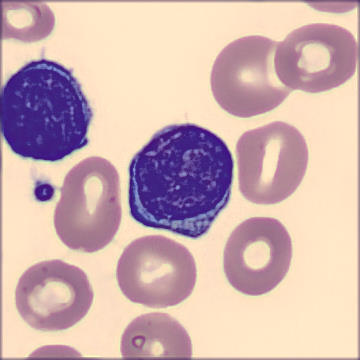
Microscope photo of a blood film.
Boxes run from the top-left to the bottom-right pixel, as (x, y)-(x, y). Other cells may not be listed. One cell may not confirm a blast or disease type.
Lymphocyte: (1, 58)-(94, 163)
Lymphocyte: (126, 121)-(235, 238)